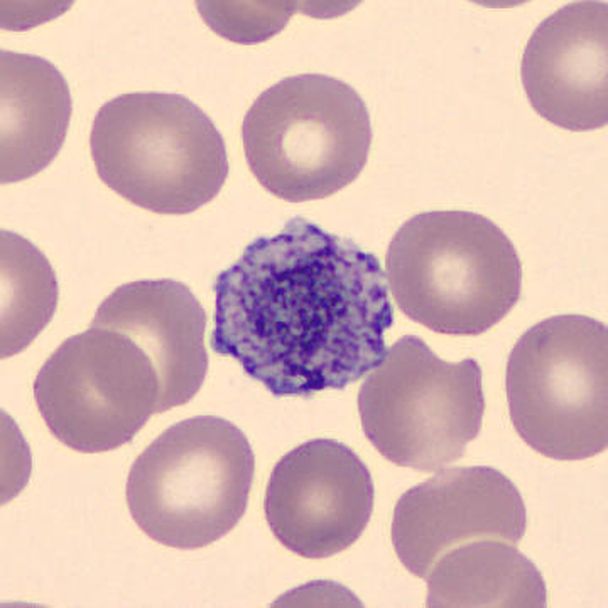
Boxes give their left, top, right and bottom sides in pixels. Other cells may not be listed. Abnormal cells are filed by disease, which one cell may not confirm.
Stained blood film.
Giant platelet: left=210, top=215, right=393, bottom=400